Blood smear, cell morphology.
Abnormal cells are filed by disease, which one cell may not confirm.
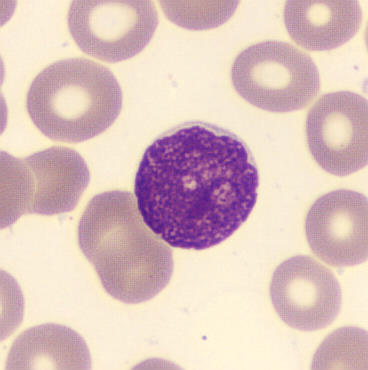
Myeloblast.